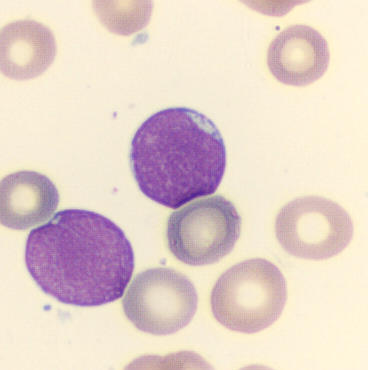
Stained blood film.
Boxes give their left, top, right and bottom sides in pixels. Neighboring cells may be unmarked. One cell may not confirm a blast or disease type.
Lymphoblast: left=22, top=207, right=136, bottom=308
Lymphoblast: left=127, top=102, right=228, bottom=209